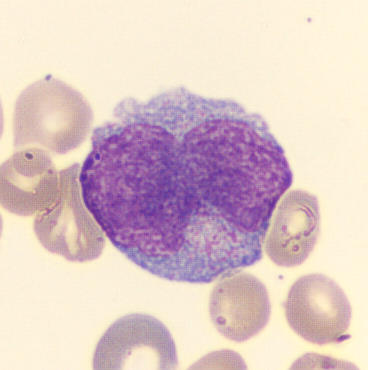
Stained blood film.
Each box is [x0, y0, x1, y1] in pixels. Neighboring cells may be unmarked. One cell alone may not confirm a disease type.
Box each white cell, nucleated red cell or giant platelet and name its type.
Acute promyelocytic leukemia (AML-M3) cell: [78, 84, 292, 289]